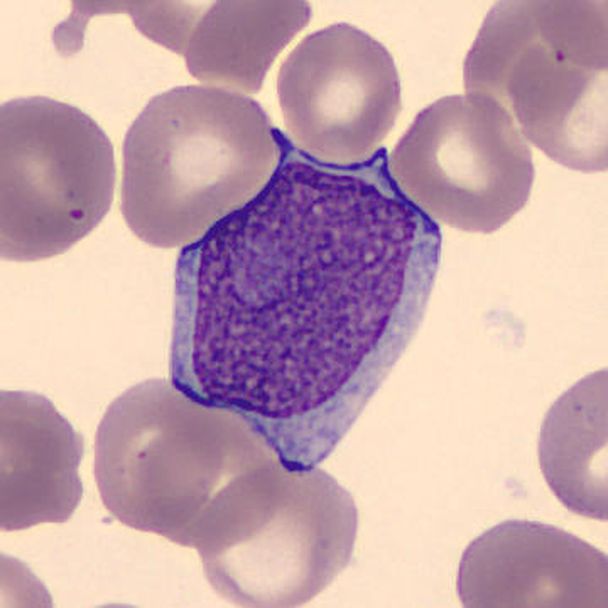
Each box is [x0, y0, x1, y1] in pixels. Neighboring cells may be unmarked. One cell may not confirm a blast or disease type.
Stained blood film.
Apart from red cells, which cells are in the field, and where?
Myeloblast: [169, 132, 447, 468]